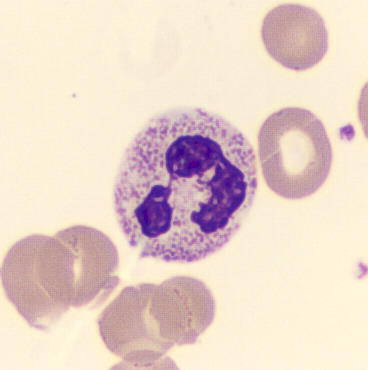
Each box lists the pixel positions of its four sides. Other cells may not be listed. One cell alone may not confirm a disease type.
Peripheral blood smear.
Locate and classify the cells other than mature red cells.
Neutrophil: left=112, top=105, right=259, bottom=266